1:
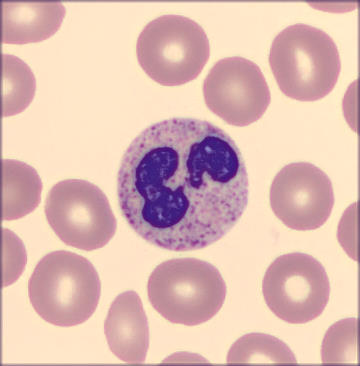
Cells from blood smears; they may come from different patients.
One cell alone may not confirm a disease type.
Neutrophil.
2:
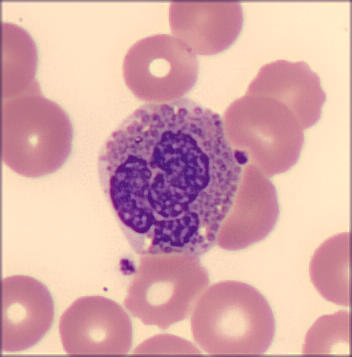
Eosinophil.